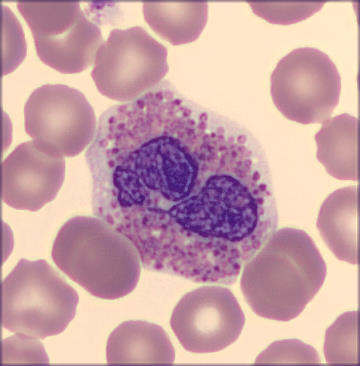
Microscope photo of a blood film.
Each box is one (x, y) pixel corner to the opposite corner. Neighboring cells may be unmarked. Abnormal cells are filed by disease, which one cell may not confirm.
(89, 83) to (273, 286): eosinophil